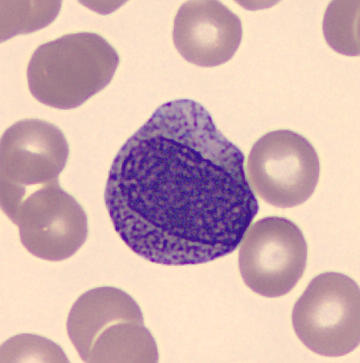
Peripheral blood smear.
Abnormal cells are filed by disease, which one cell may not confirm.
Myelocyte.